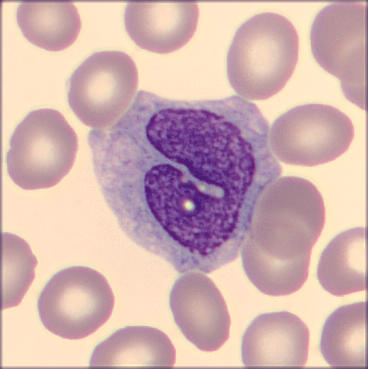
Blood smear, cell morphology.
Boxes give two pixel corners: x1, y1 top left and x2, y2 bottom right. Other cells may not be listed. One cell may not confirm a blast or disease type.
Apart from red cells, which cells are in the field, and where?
Monocyte: x1=89 y1=86 x2=280 y2=277